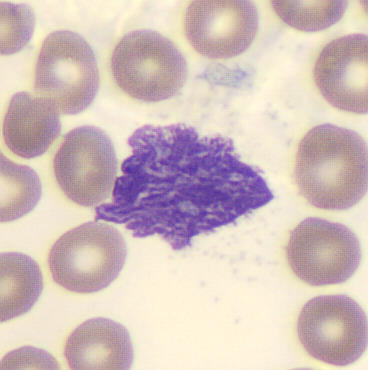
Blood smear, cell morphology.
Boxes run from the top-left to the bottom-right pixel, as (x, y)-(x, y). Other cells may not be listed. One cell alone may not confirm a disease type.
(94, 116)-(270, 252): lysed cell